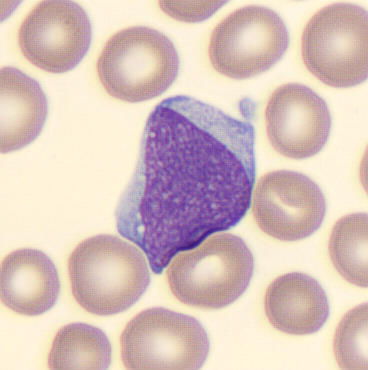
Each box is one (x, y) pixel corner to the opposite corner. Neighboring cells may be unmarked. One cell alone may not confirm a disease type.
Blood smear, cell morphology.
Lymphoblast: (115, 92) to (257, 274)